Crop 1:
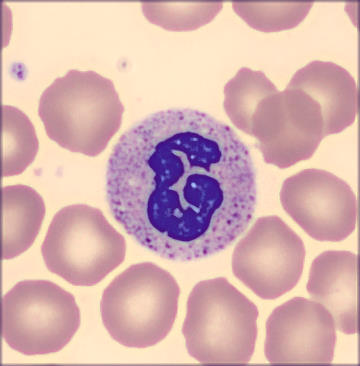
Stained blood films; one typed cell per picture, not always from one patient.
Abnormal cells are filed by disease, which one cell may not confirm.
Neutrophil.
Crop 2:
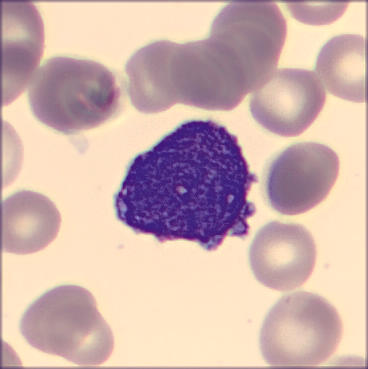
Acute promyelocytic leukemia (AML-M3) cell.